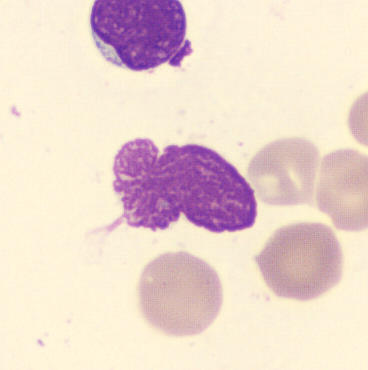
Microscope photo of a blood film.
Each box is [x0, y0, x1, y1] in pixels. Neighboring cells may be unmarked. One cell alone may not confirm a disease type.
[108, 136, 260, 236]: lysed cell